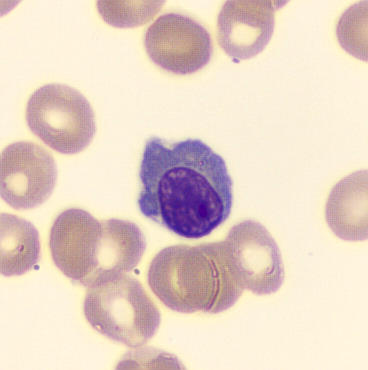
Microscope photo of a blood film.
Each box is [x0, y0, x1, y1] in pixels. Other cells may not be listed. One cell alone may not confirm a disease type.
[135, 133, 237, 241]: erythroblast